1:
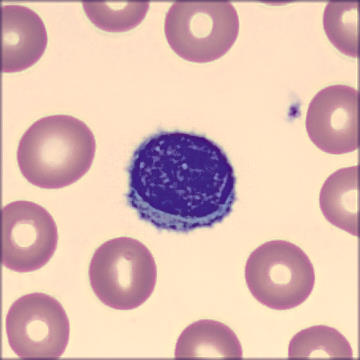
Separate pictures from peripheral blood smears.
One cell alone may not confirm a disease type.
Chronic lymphocytic leukemia cell.
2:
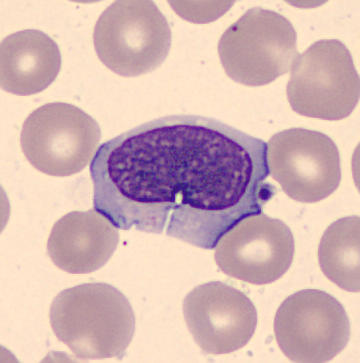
Hyperbasophilic/activated lymphocyte.